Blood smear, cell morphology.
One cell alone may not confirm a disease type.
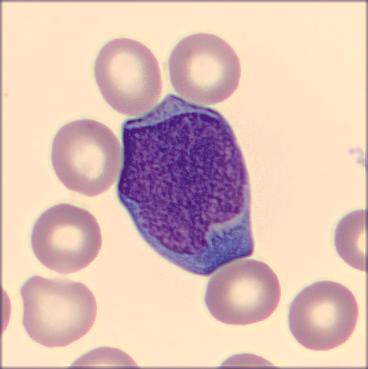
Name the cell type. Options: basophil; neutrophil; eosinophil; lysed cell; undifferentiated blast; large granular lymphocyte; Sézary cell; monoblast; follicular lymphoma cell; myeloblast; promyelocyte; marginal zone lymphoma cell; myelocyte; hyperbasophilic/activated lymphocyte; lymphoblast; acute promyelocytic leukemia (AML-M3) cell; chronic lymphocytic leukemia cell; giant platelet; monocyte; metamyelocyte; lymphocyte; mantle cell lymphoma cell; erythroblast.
Myeloblast.